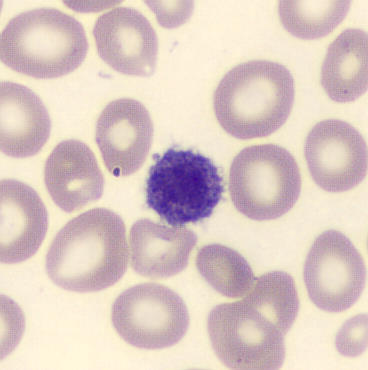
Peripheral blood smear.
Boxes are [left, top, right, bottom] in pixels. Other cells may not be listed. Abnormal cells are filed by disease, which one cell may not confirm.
Giant platelet: [141, 144, 227, 227]